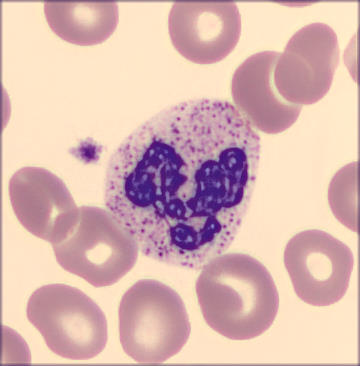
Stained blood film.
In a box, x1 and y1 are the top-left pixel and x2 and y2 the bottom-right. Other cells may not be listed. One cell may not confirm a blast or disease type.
Neutrophil: x1=102 y1=97 x2=261 y2=271